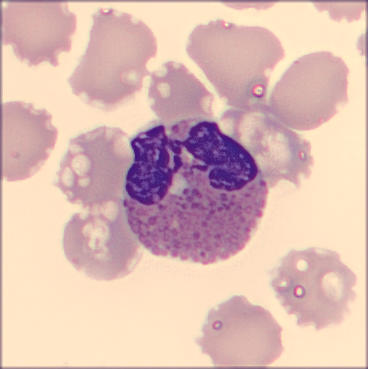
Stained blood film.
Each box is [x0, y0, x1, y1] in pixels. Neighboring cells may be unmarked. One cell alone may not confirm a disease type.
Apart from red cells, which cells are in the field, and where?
Eosinophil: [120, 115, 272, 264]